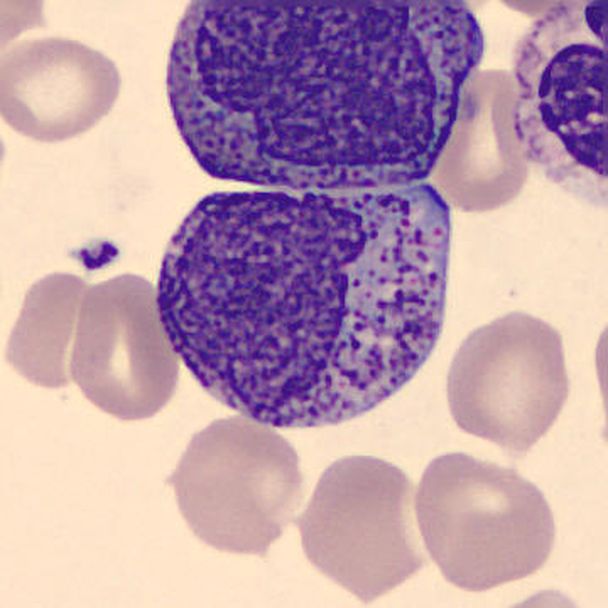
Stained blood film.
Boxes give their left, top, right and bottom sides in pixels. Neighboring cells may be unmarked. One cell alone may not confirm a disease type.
left=154, top=185, right=442, bottom=431: promyelocyte